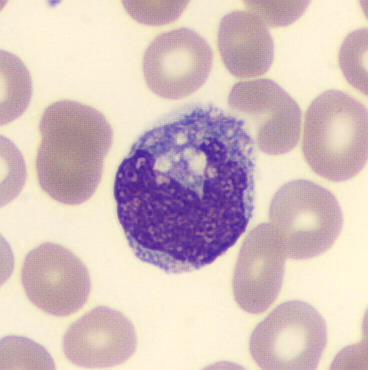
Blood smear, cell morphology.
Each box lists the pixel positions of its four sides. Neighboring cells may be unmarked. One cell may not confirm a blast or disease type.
Monocyte: left=110, top=102, right=259, bottom=276